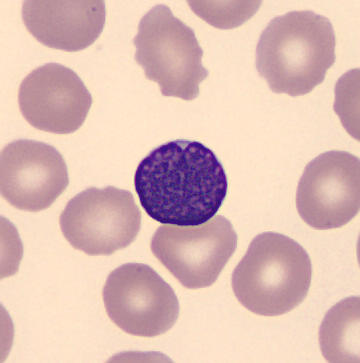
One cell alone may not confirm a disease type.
Stained blood film.
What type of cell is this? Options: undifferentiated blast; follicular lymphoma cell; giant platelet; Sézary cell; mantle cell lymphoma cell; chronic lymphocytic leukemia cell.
This is a follicular lymphoma cell.